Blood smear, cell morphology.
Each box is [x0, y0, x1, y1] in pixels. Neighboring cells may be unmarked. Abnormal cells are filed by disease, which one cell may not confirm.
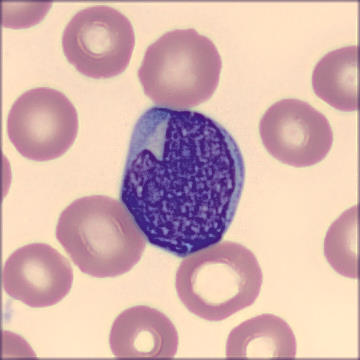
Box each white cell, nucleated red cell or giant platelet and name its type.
Undifferentiated blast: [118, 103, 248, 256]